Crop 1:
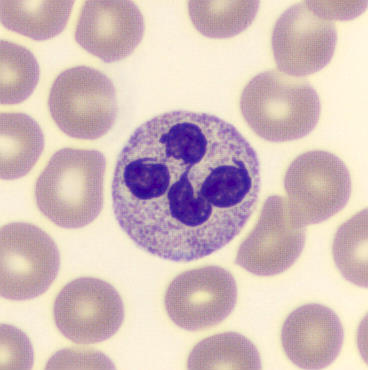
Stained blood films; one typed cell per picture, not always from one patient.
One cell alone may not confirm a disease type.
Neutrophil.
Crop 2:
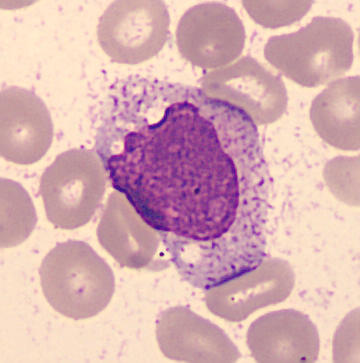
Myelocyte.